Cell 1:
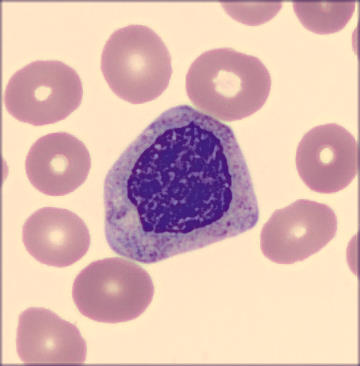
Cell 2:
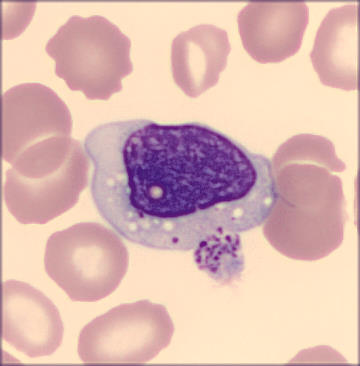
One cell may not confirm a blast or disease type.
Separate pictures from peripheral blood smears.
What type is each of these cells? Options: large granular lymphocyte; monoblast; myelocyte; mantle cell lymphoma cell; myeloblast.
Cell 1: myelocyte
Cell 2: large granular lymphocyte